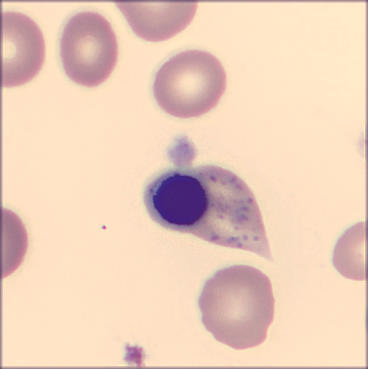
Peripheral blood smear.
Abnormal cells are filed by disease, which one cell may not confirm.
Erythroblast.